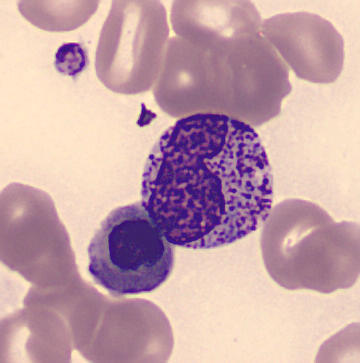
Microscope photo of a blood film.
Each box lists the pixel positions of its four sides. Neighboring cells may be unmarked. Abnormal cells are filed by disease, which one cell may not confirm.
left=93, top=196, right=185, bottom=283: erythroblast
left=139, top=111, right=274, bottom=252: metamyelocyte